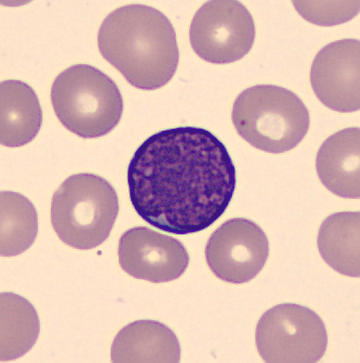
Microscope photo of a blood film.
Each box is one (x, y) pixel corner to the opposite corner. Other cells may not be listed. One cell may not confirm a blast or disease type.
Lymphoblast: (126, 123) to (237, 235)